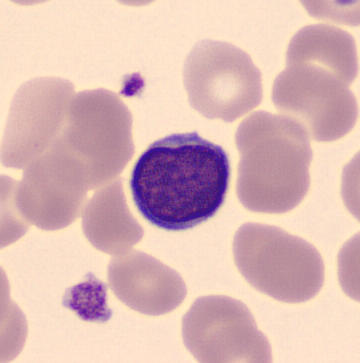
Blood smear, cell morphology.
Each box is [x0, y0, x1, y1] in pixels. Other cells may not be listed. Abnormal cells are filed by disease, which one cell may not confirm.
[129, 131, 230, 231]: lymphocyte